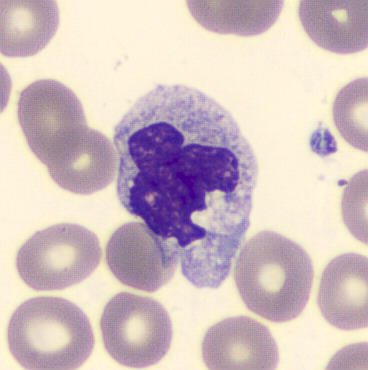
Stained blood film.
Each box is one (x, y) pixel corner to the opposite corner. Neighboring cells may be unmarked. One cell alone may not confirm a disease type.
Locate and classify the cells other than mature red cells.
Monocyte: (111, 82) to (259, 290)